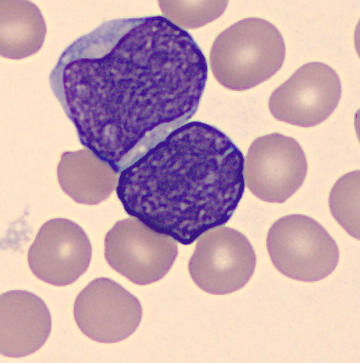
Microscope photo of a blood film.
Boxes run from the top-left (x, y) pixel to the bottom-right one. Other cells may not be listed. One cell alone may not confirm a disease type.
Lymphoblast: (48, 14) to (207, 171)
Lymphoblast: (117, 120) to (246, 244)